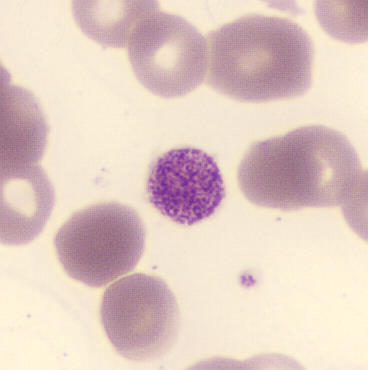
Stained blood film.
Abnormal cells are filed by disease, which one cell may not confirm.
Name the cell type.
Giant platelet.